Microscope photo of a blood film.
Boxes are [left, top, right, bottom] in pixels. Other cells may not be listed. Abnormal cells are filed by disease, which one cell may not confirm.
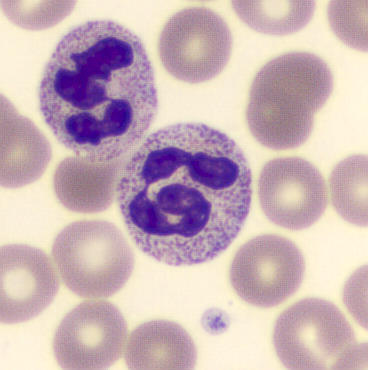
[117, 119, 255, 269]: neutrophil